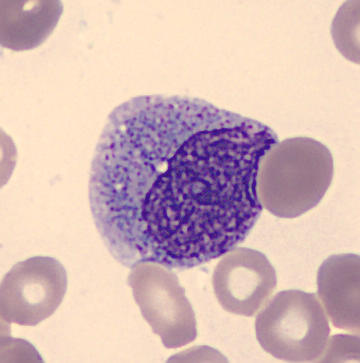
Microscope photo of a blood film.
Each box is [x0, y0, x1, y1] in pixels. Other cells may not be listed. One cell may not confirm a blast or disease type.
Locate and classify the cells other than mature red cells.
Monocyte: [82, 90, 275, 274]